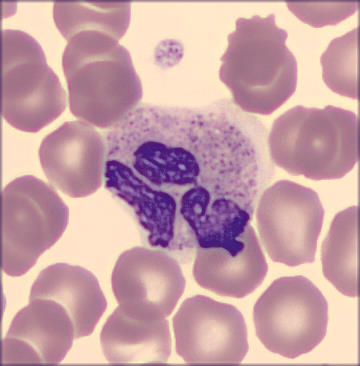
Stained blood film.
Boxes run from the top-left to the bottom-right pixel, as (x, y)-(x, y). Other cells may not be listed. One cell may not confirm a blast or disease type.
(100, 101)-(264, 252): neutrophil